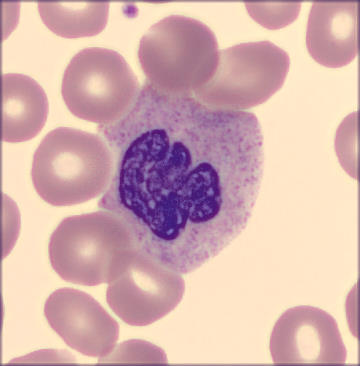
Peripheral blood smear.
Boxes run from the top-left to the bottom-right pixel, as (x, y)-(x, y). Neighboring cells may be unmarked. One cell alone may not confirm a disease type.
Neutrophil: (96, 82)-(267, 274)